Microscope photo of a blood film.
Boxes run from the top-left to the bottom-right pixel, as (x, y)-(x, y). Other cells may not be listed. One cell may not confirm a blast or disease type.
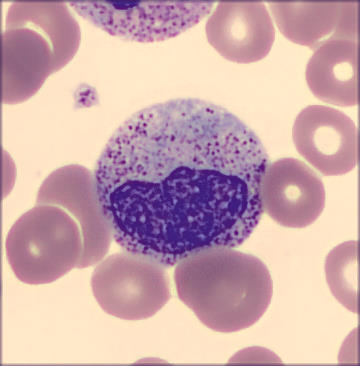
Metamyelocyte: (57, 0)-(224, 46)
Metamyelocyte: (93, 95)-(270, 267)